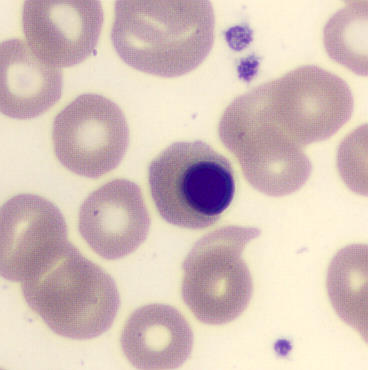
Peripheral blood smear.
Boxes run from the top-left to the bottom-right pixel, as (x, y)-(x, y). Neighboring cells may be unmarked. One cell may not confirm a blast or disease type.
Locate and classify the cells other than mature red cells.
Erythroblast: (147, 138)-(236, 230)